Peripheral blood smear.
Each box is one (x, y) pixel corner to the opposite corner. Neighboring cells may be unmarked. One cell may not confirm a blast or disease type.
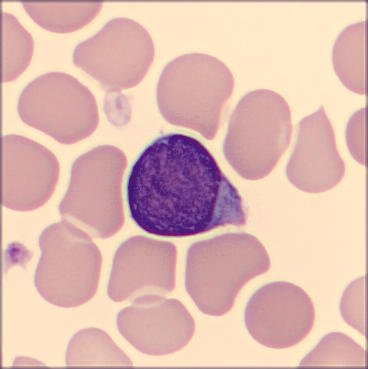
(124, 132) to (244, 238): Sézary cell